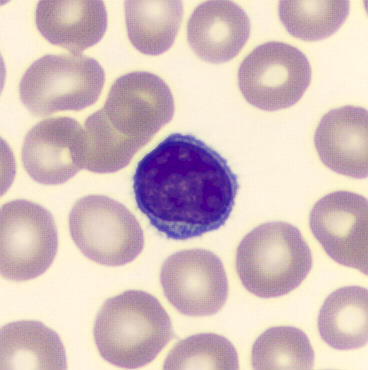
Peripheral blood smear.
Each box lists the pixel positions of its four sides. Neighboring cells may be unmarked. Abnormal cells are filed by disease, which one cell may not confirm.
Marginal zone lymphoma cell: left=131, top=128, right=241, bottom=242